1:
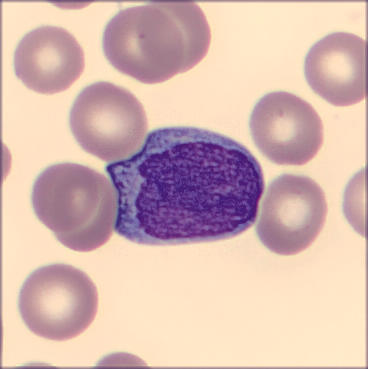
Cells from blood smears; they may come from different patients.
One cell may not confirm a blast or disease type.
Myeloblast.
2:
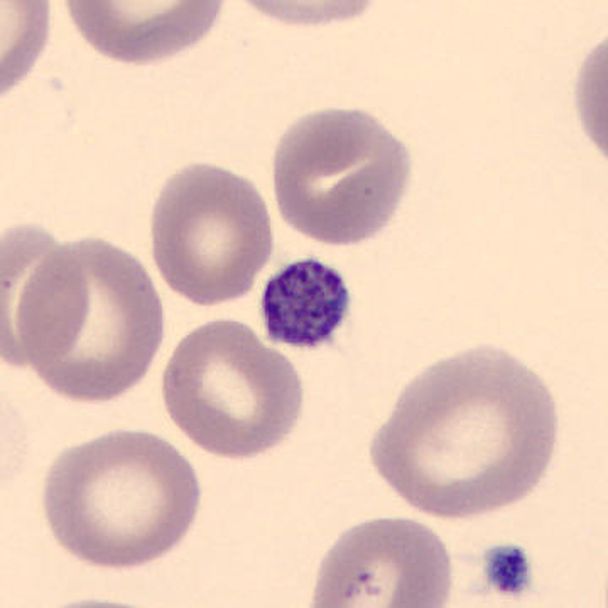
Giant platelet.
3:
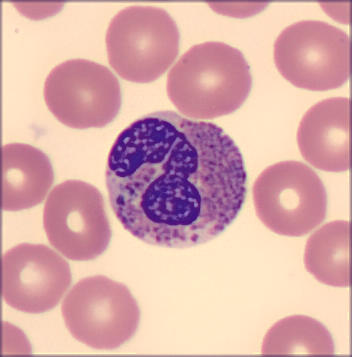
Eosinophil.
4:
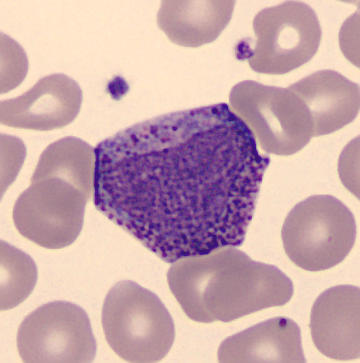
Promyelocyte.
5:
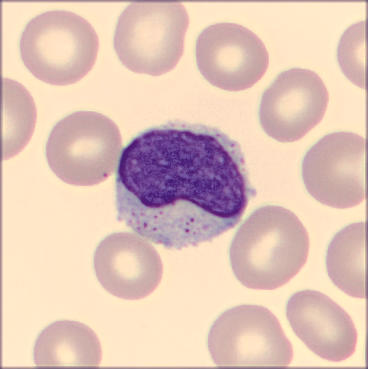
Large granular lymphocyte.
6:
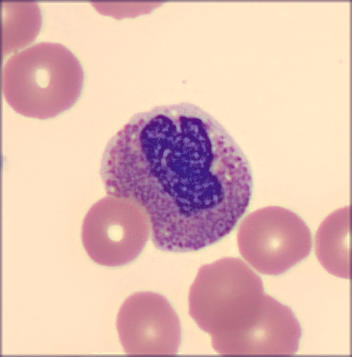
Eosinophil.
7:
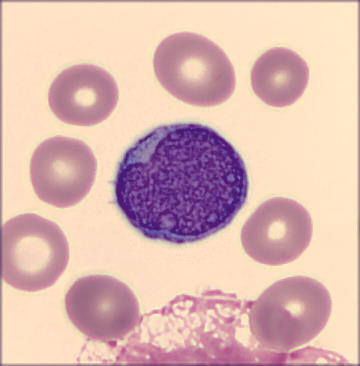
Lymphoblast.
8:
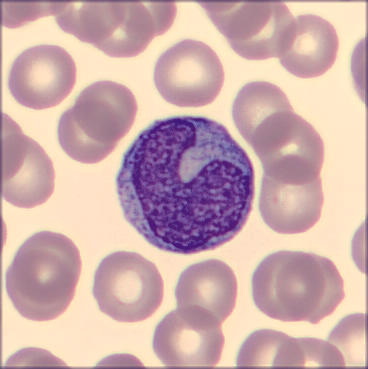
Monocyte.